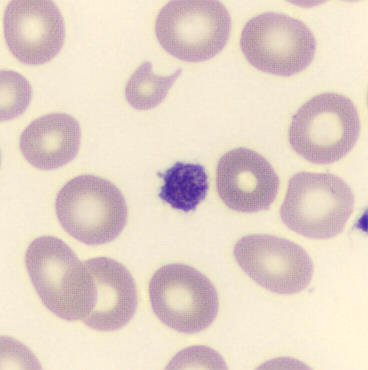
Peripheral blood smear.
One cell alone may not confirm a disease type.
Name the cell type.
Giant platelet.